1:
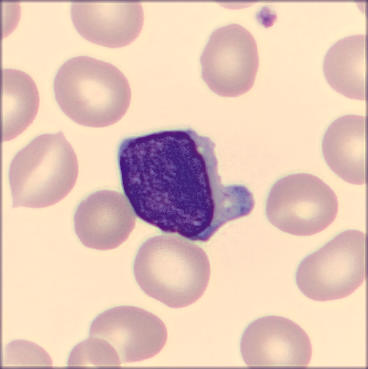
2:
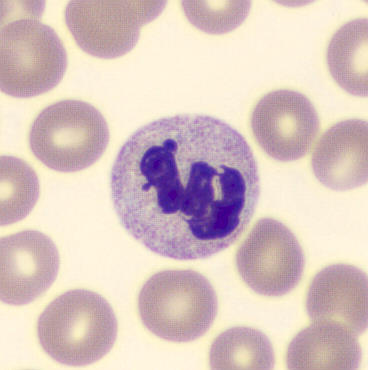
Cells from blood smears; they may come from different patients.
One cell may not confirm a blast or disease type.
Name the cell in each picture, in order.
1: Sézary cell
2: neutrophil